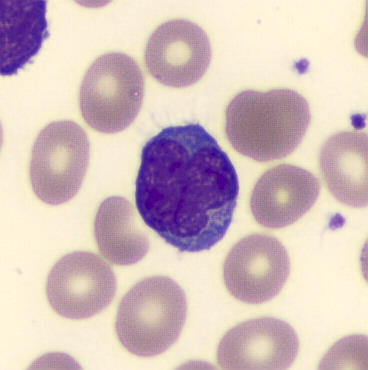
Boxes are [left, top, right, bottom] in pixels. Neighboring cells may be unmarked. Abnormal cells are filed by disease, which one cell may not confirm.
Peripheral blood smear.
[131, 119, 242, 255]: hyperbasophilic/activated lymphocyte